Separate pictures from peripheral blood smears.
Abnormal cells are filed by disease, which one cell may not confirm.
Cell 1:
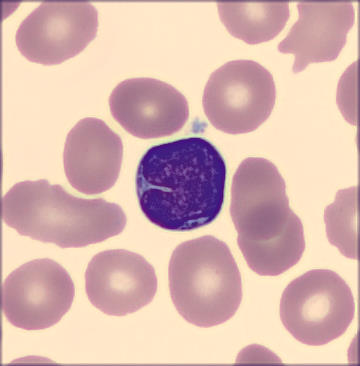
Follicular lymphoma cell.
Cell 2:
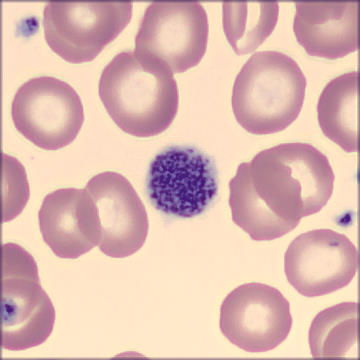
Giant platelet.
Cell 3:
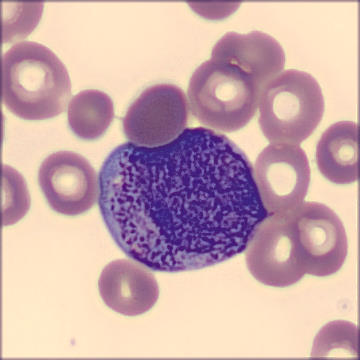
Acute promyelocytic leukemia (AML-M3) cell.